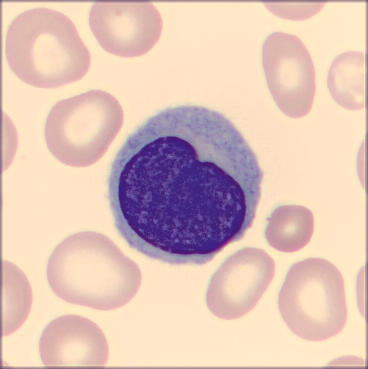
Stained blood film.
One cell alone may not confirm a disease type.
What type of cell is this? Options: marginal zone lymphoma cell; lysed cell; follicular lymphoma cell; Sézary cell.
This is a Sézary cell.